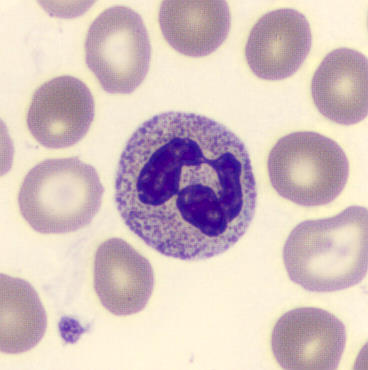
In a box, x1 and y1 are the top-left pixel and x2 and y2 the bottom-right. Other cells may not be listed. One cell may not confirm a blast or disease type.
Blood smear, cell morphology.
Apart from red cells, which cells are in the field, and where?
Neutrophil: x1=113 y1=106 x2=259 y2=261